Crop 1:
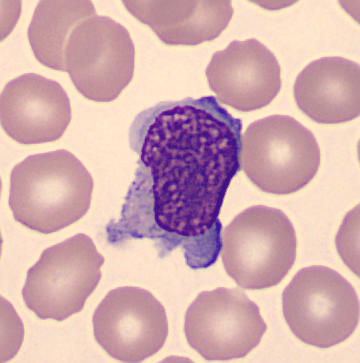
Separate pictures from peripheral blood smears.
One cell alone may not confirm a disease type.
Large granular lymphocyte.
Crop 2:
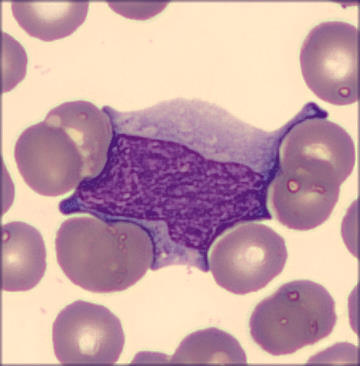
Hyperbasophilic/activated lymphocyte.
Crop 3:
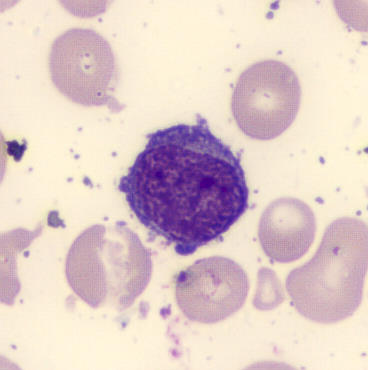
Lymphoblast.
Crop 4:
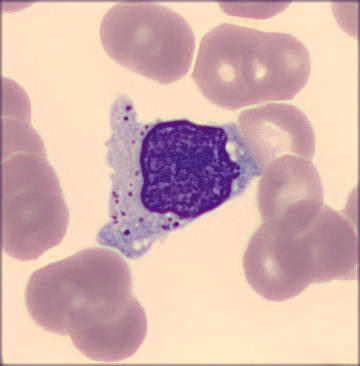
Large granular lymphocyte.
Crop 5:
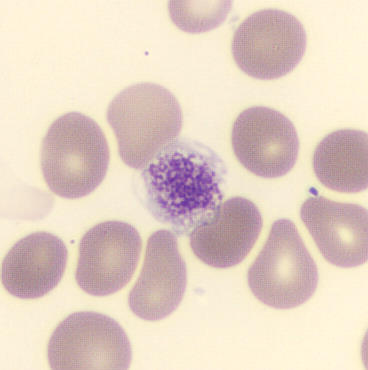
Giant platelet.
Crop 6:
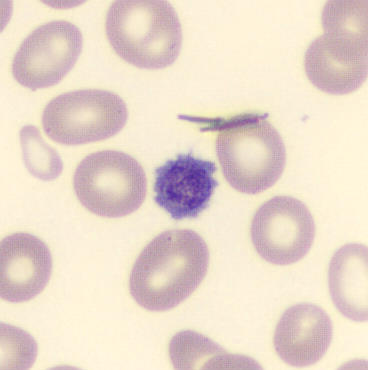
Giant platelet.